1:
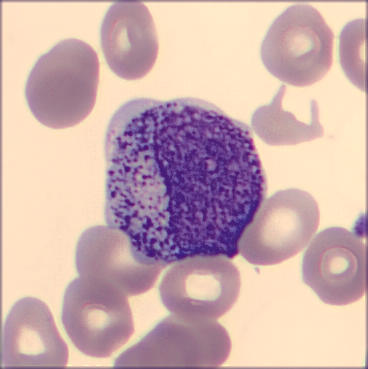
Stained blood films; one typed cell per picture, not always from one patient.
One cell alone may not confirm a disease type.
Promyelocyte.
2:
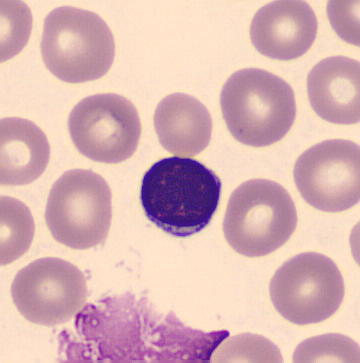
Chronic lymphocytic leukemia cell.
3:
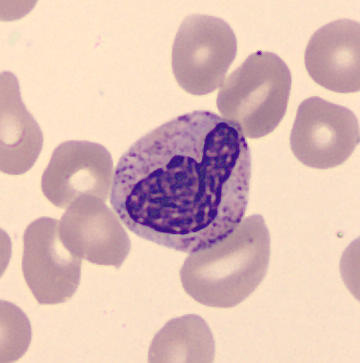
Metamyelocyte.